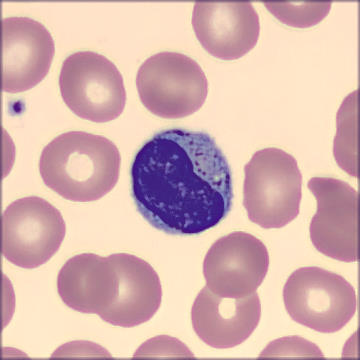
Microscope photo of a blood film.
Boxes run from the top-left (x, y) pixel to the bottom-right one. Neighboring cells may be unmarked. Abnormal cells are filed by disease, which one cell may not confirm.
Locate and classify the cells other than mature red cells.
Large granular lymphocyte: (128, 125) to (235, 236)